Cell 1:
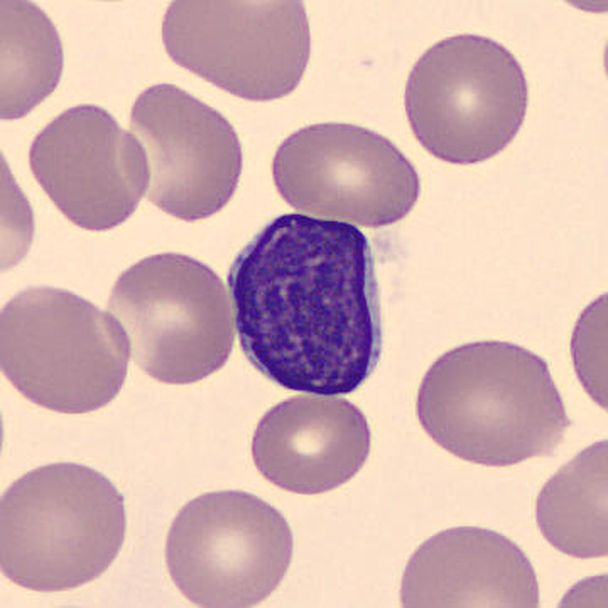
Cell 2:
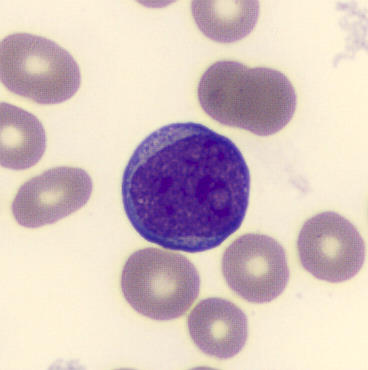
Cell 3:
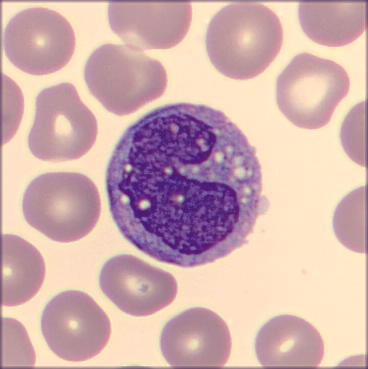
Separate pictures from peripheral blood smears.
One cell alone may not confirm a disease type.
Cell 1: chronic lymphocytic leukemia cell
Cell 2: undifferentiated blast
Cell 3: monocyte